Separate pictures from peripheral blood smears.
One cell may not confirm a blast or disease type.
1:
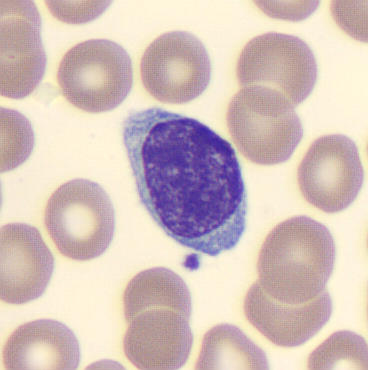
Chronic lymphocytic leukemia cell.
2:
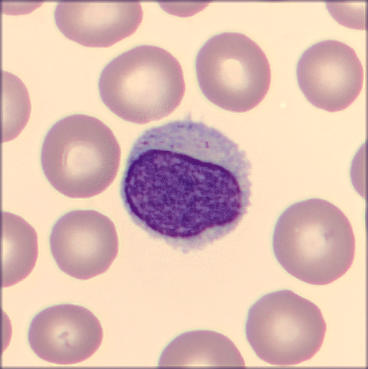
Large granular lymphocyte.
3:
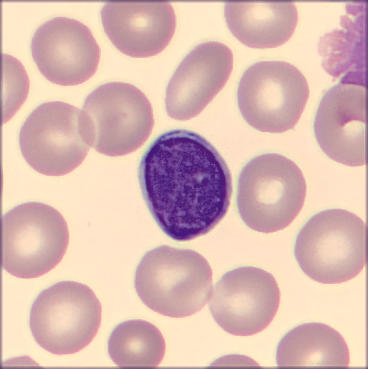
Chronic lymphocytic leukemia cell.